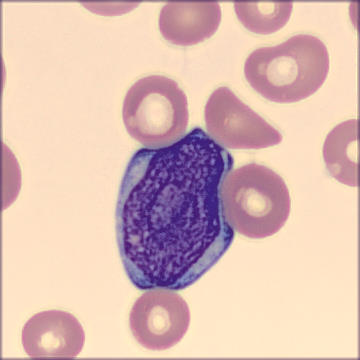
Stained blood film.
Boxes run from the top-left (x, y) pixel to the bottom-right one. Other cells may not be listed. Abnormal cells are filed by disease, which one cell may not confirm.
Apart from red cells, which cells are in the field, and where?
Undifferentiated blast: (113, 126) to (237, 291)